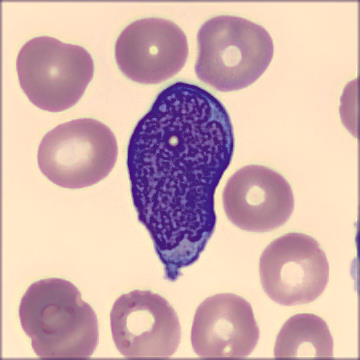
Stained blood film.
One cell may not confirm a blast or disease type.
This is an undifferentiated blast.